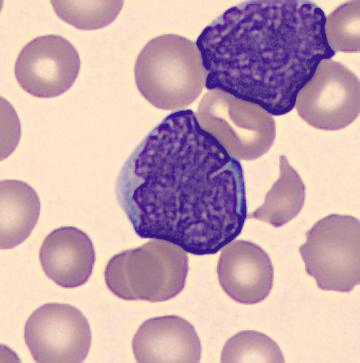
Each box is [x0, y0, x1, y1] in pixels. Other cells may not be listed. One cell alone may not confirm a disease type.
Blood smear, cell morphology.
Lymphoblast: [115, 108, 250, 257]
Lymphoblast: [193, 0, 330, 117]